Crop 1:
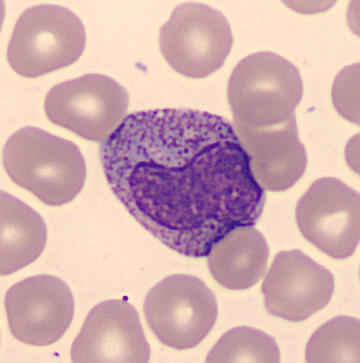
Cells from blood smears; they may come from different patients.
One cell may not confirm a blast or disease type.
Myelocyte.
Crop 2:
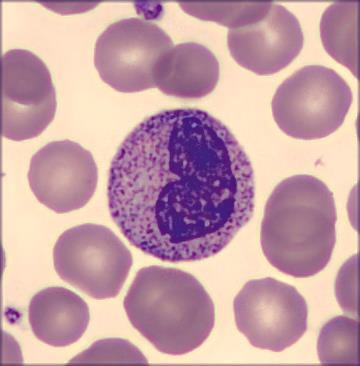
Metamyelocyte.
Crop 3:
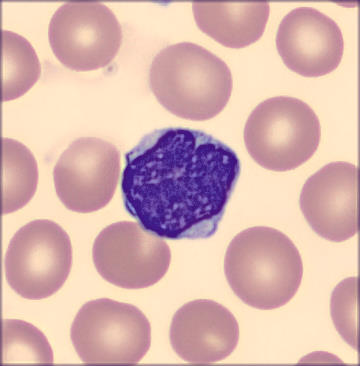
Follicular lymphoma cell.